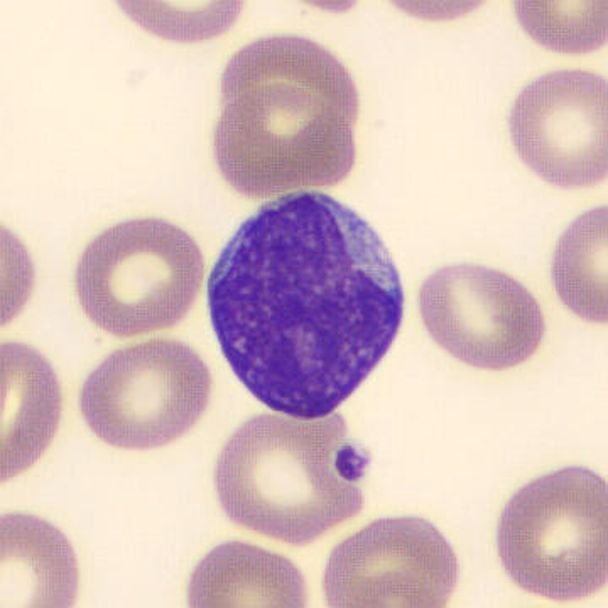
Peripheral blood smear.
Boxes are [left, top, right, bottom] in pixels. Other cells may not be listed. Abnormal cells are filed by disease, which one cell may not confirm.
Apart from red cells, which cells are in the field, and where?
Monoblast: [205, 184, 410, 421]